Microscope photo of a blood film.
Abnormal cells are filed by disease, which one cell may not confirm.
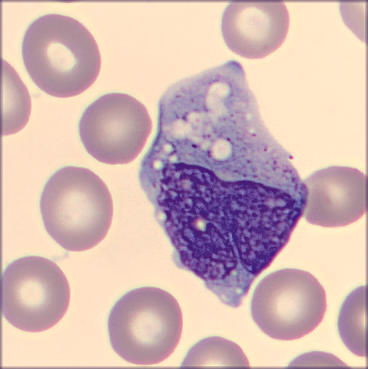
Monocyte.